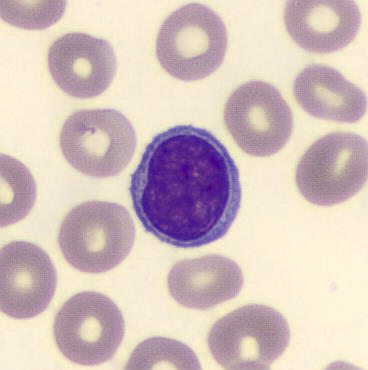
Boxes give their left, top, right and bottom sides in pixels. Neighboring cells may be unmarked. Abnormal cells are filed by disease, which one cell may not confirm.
Microscope photo of a blood film.
left=128, top=121, right=244, bottom=250: lymphocyte